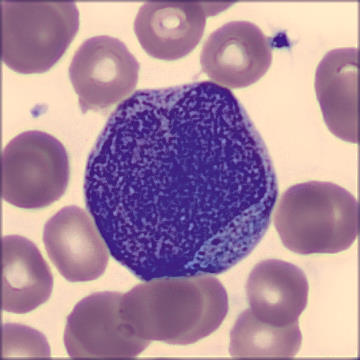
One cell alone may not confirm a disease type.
Blood smear, cell morphology.
Cell type: acute promyelocytic leukemia (AML-M3) cell.